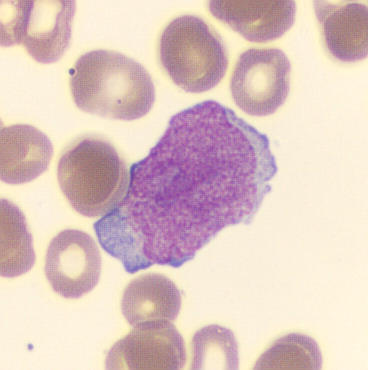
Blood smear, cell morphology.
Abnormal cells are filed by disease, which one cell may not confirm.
This is an acute promyelocytic leukemia (AML-M3) cell.